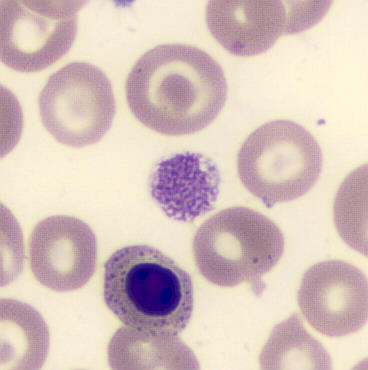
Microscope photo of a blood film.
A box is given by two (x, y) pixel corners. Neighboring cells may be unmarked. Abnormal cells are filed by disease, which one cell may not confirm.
Giant platelet: (131, 133)-(230, 224)